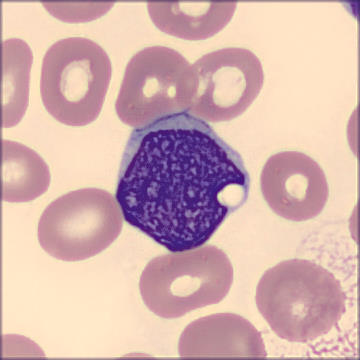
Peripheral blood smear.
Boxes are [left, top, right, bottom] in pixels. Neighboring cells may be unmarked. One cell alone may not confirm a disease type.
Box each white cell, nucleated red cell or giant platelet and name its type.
Undifferentiated blast: [113, 111, 251, 255]
Undifferentiated blast: [334, 2, 360, 29]